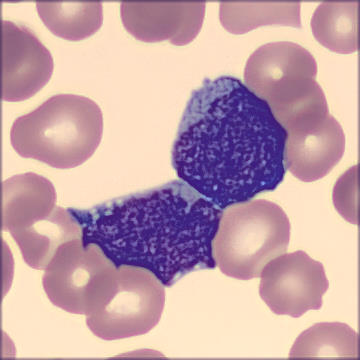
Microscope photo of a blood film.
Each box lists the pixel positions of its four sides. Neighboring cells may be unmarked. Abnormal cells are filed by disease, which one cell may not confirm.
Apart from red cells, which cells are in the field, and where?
Lymphoblast: left=86, top=176, right=222, bottom=286
Lymphoblast: left=171, top=74, right=287, bottom=207